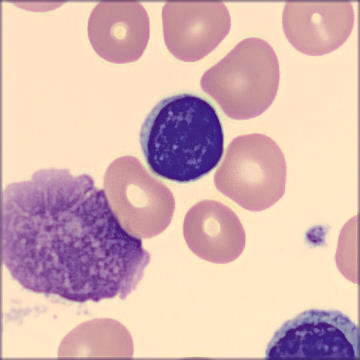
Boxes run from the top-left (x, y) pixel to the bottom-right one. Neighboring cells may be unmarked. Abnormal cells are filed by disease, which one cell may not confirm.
Microscope photo of a blood film.
Lysed cell: (0, 171) to (156, 294)
Chronic lymphocytic leukemia cell: (139, 90) to (225, 182)